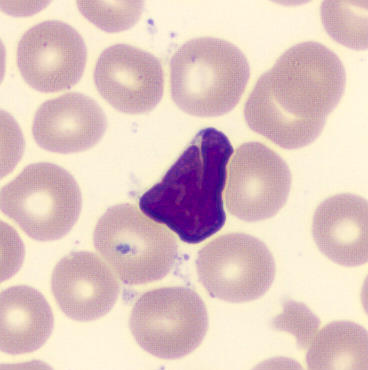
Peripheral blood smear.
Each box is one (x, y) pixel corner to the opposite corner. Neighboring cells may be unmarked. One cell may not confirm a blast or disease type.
Follicular lymphoma cell: (139, 125) to (233, 244)